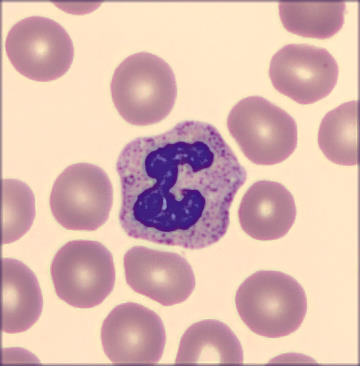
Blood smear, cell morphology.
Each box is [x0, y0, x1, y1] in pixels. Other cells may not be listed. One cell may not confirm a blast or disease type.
Neutrophil: [115, 118, 246, 251]